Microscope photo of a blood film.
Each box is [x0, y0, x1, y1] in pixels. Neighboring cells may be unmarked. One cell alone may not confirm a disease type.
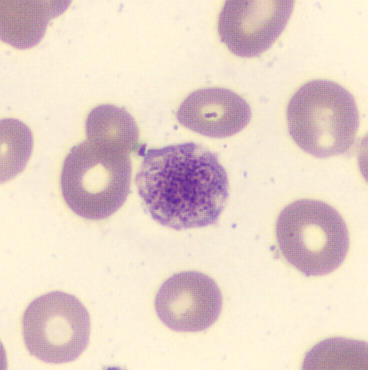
[135, 138, 231, 233]: giant platelet